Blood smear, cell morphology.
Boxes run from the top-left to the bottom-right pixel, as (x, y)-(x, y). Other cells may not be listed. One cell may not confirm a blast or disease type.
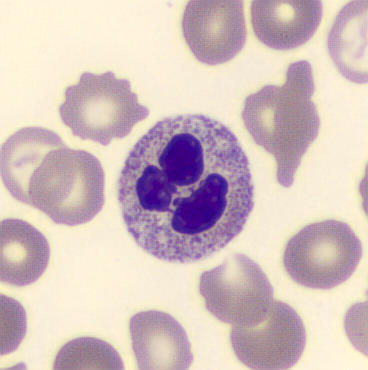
Neutrophil: (115, 110)-(258, 266)